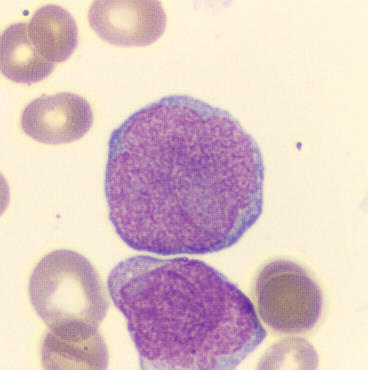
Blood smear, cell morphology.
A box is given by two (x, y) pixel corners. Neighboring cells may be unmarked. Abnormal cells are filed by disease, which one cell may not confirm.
(74, 267)-(299, 370): acute promyelocytic leukemia (AML-M3) cell
(99, 92)-(268, 257): acute promyelocytic leukemia (AML-M3) cell